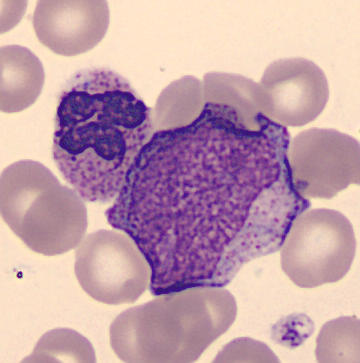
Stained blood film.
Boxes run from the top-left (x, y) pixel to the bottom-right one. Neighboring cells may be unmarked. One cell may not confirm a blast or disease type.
Promyelocyte: (111, 76) to (299, 296)